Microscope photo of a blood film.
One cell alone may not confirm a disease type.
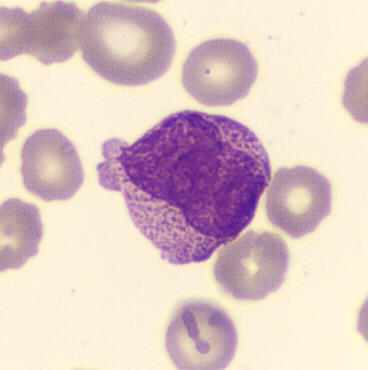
Cell type: acute promyelocytic leukemia (AML-M3) cell.